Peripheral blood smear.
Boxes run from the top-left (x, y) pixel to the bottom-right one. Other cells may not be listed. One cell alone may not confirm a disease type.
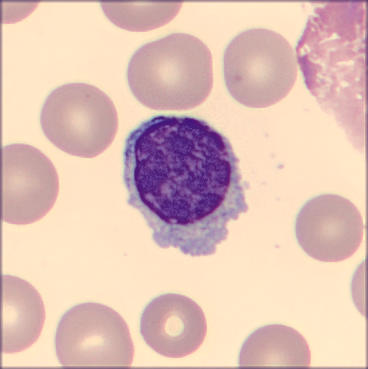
Chronic lymphocytic leukemia cell: (122, 112) to (246, 259)
Lysed cell: (282, 7) to (368, 147)